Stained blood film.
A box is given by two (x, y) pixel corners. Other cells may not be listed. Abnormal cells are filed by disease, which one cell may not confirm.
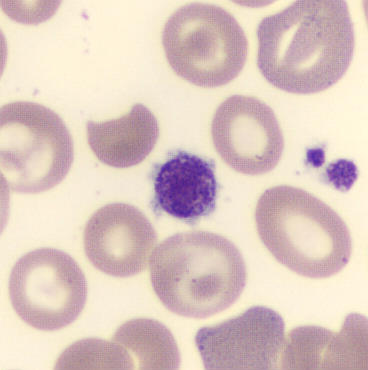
Giant platelet: (127, 140)-(226, 227)